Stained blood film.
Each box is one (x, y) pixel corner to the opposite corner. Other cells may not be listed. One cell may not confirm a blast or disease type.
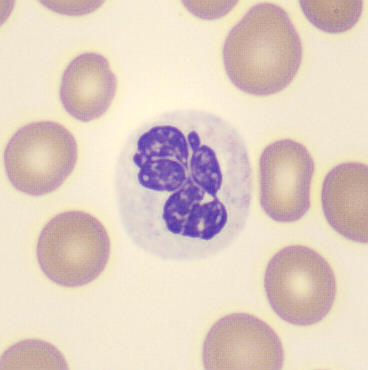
Neutrophil: (111, 100) to (256, 265)